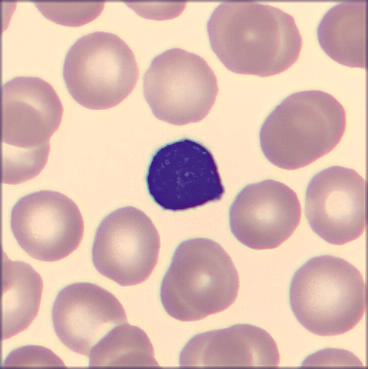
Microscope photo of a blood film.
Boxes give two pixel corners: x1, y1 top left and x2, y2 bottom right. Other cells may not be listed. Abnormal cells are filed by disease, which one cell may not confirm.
Lymphocyte: x1=143 y1=136 x2=225 y2=212